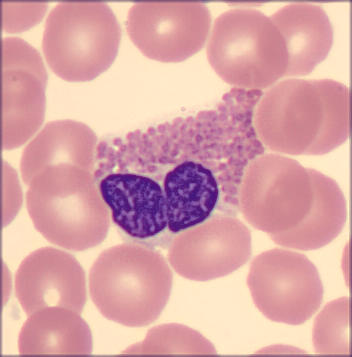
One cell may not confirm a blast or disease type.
Peripheral blood smear.
The cell is an eosinophil.